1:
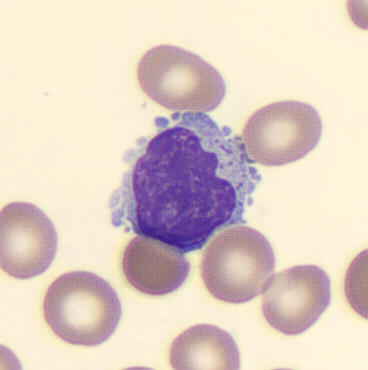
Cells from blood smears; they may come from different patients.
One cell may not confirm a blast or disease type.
Large granular lymphocyte.
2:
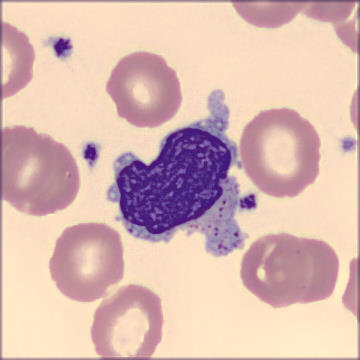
Large granular lymphocyte.
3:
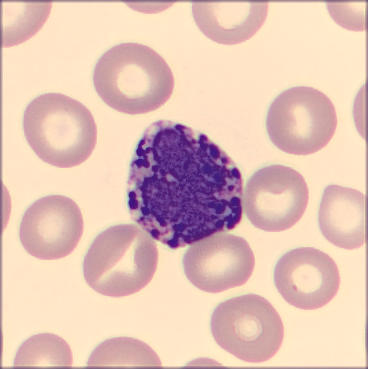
Basophil.